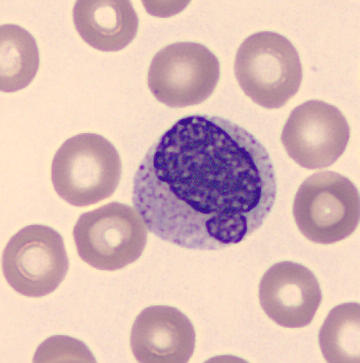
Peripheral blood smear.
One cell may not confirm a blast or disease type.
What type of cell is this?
Metamyelocyte.